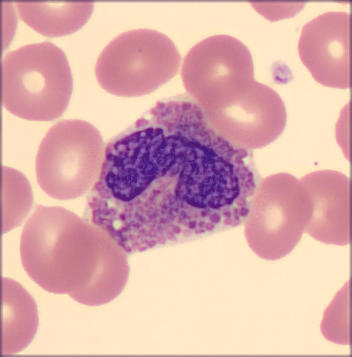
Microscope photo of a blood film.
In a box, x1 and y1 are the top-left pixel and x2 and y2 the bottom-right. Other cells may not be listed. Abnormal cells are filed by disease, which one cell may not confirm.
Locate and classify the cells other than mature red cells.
Eosinophil: x1=87 y1=97 x2=256 y2=253